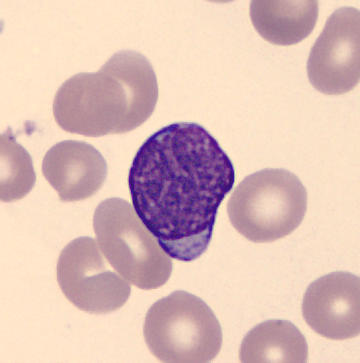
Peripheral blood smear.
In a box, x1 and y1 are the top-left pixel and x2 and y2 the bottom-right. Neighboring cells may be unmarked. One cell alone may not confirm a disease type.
Lymphoblast: x1=125 y1=119 x2=235 y2=262